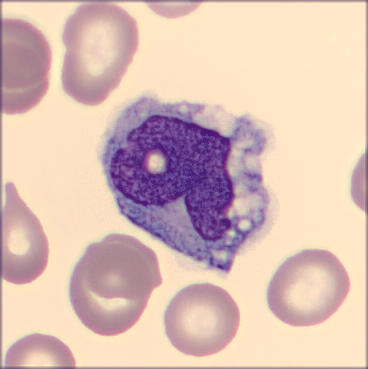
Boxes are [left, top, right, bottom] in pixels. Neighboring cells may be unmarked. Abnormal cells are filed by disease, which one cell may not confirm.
Peripheral blood smear.
Monocyte: [96, 93, 275, 276]